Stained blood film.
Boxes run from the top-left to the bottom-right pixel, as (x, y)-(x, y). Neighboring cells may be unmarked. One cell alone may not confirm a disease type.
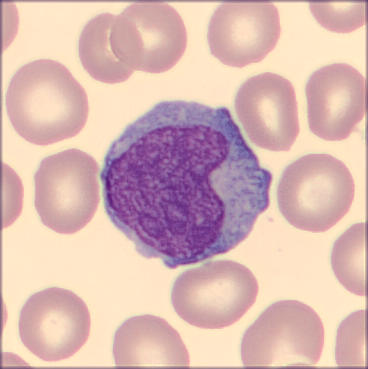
(96, 98)-(272, 270): hyperbasophilic/activated lymphocyte